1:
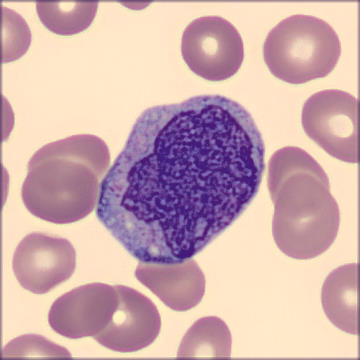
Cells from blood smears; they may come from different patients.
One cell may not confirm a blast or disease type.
Acute promyelocytic leukemia (AML-M3) cell.
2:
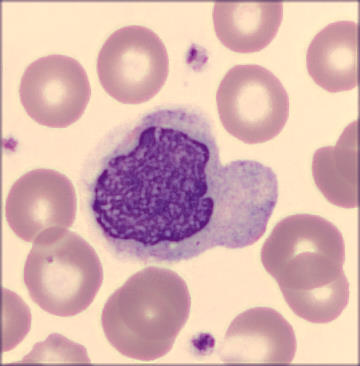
Monocyte.